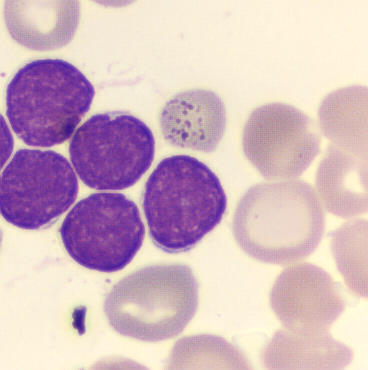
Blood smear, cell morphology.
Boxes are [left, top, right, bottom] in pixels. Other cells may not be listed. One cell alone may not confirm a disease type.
Follicular lymphoma cell: [1, 57, 93, 146]
Follicular lymphoma cell: [2, 145, 60, 232]
Follicular lymphoma cell: [61, 193, 153, 277]
Follicular lymphoma cell: [67, 108, 157, 191]
Follicular lymphoma cell: [142, 152, 227, 255]
5 cells are marked: follicular lymphoma cell (5).